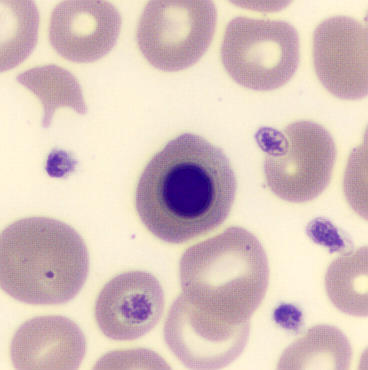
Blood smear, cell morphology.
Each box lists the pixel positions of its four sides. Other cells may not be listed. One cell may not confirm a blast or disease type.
Erythroblast: left=134, top=131, right=237, bottom=243